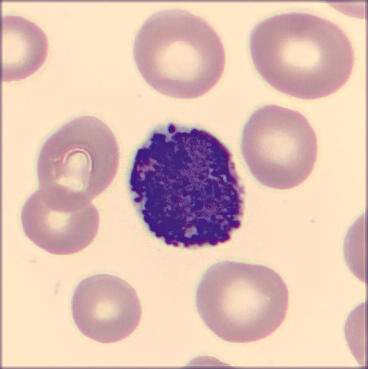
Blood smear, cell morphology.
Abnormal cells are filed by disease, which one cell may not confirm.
Basophil.